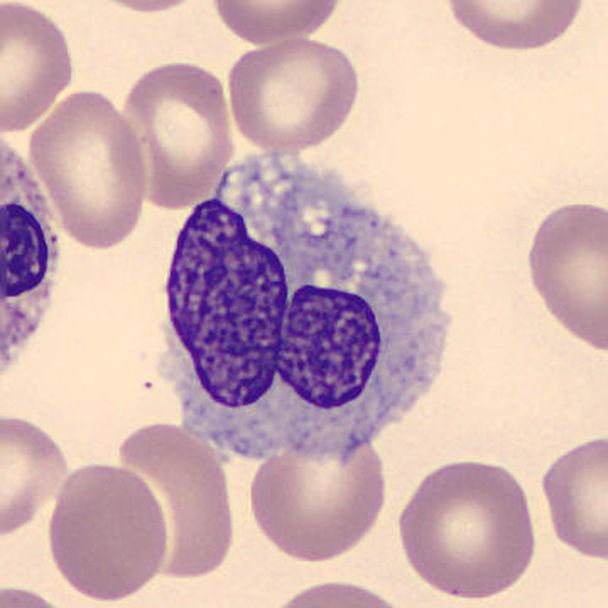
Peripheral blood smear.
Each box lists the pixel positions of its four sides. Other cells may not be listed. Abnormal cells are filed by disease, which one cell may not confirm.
Monocyte: left=162, top=147, right=449, bottom=468